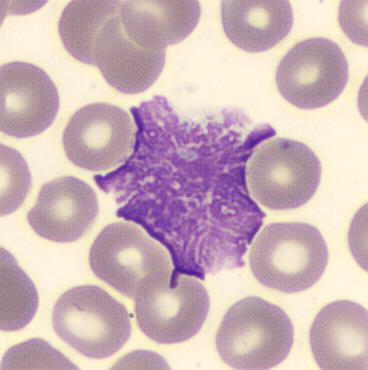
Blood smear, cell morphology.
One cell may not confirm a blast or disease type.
Lysed cell.